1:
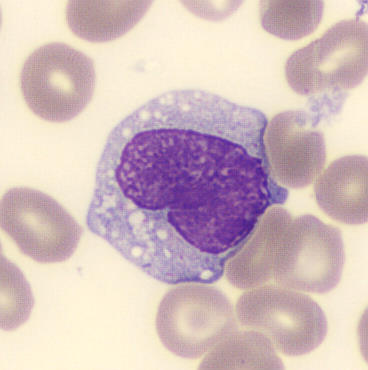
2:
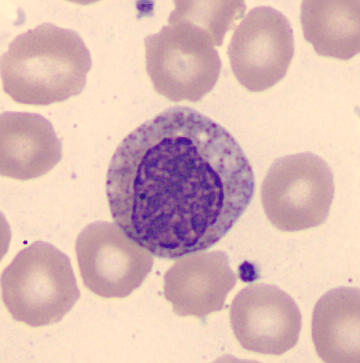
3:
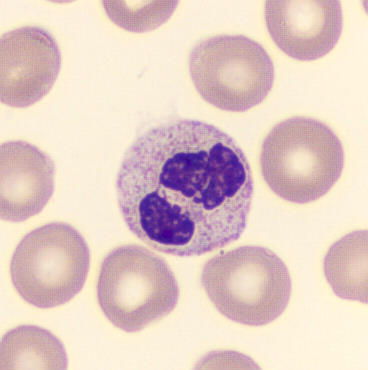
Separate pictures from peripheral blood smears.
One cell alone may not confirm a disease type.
1: monocyte
2: myelocyte
3: neutrophil